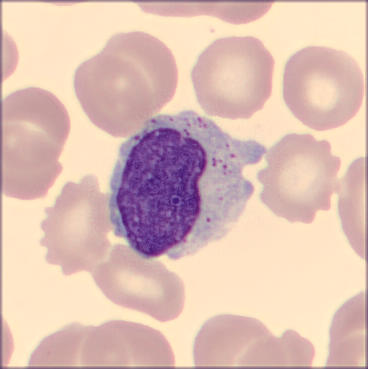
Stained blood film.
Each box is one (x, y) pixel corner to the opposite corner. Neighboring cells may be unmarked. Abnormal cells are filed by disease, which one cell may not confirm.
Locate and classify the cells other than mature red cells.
Large granular lymphocyte: (105, 109) to (252, 262)